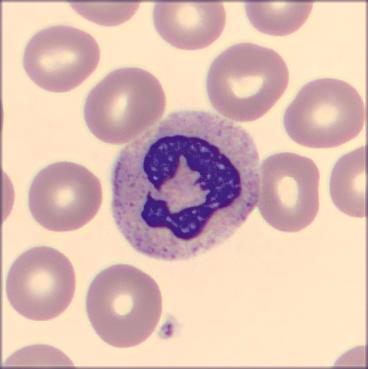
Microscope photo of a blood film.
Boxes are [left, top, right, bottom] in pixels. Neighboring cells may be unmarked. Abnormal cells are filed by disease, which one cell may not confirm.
Neutrophil: [109, 109, 260, 261]